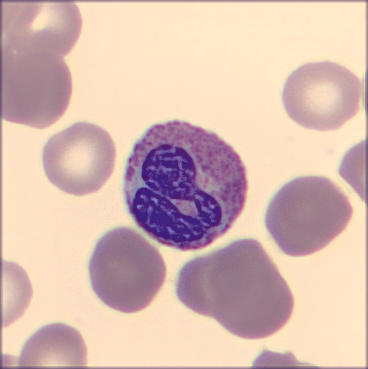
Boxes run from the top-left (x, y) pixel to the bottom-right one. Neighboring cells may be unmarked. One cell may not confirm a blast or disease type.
Blood smear, cell morphology.
Eosinophil: (121, 119) to (249, 252)